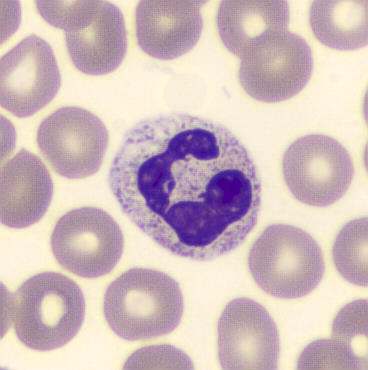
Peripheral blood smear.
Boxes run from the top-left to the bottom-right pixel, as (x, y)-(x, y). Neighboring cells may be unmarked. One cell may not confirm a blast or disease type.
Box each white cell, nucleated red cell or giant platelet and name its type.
Neutrophil: (107, 110)-(265, 263)